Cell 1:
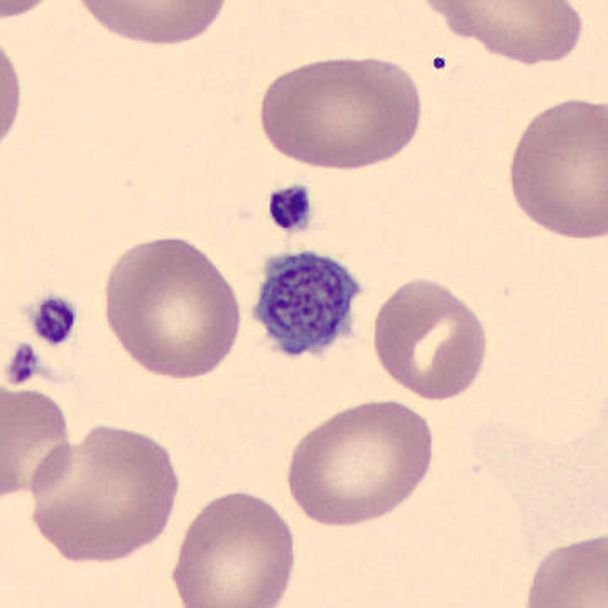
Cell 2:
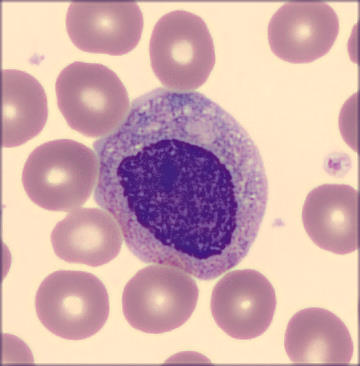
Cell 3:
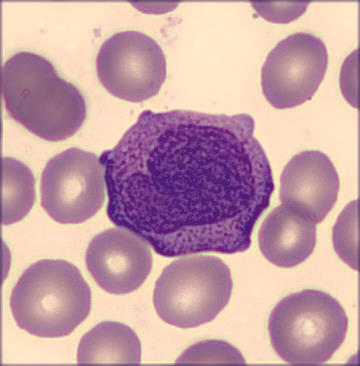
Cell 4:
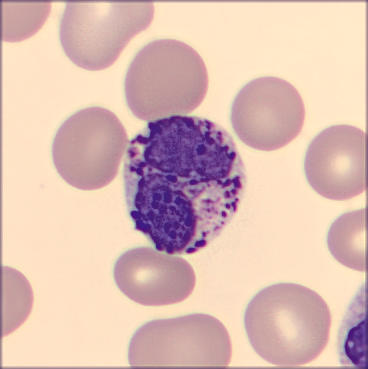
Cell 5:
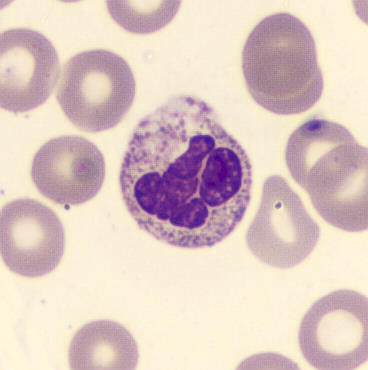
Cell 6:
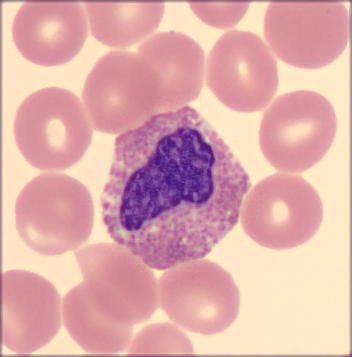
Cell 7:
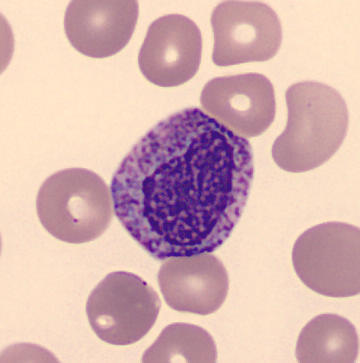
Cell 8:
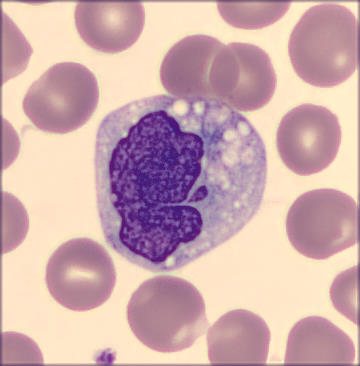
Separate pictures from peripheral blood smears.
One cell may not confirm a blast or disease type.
Cell 1: giant platelet
Cell 2: myelocyte
Cell 3: acute promyelocytic leukemia (AML-M3) cell
Cell 4: basophil
Cell 5: neutrophil
Cell 6: eosinophil
Cell 7: myelocyte
Cell 8: monocyte